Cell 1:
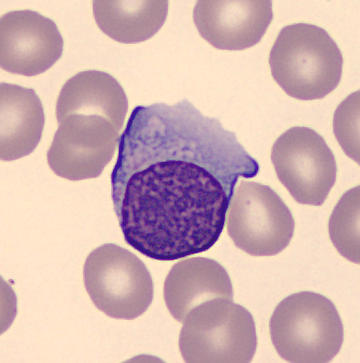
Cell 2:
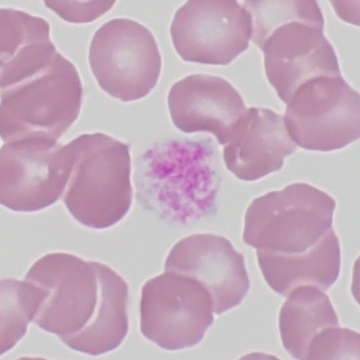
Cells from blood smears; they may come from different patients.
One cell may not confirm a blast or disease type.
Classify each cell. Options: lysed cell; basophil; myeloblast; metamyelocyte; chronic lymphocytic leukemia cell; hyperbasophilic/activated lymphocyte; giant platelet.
Cell 1: hyperbasophilic/activated lymphocyte
Cell 2: giant platelet